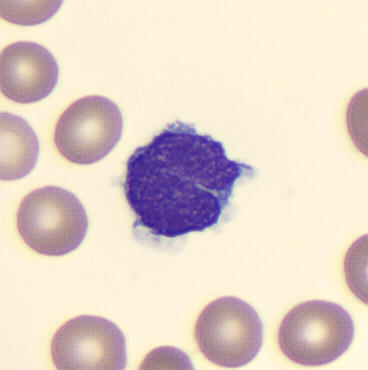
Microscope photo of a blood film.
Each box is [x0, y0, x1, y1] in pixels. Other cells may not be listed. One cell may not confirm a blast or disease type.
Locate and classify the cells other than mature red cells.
Mantle cell lymphoma cell: [122, 118, 253, 256]